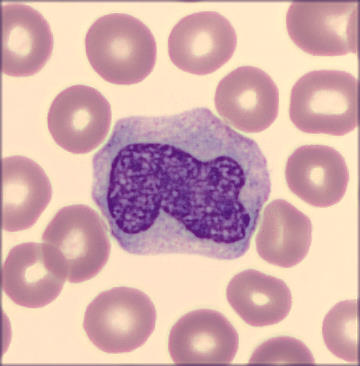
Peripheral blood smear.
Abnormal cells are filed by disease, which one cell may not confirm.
Monocyte.